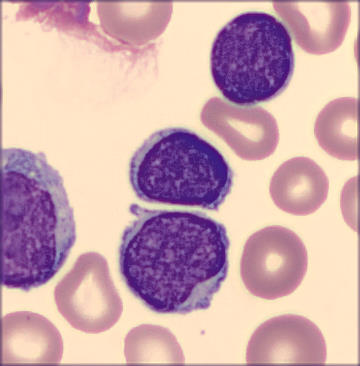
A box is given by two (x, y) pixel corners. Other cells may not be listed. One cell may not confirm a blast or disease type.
Stained blood film.
Chronic lymphocytic leukemia cell: (4, 0)-(98, 35)
Chronic lymphocytic leukemia cell: (116, 207)-(231, 314)
Chronic lymphocytic leukemia cell: (127, 124)-(234, 212)
Chronic lymphocytic leukemia cell: (207, 8)-(293, 105)
4 cells are marked: chronic lymphocytic leukemia cell (4).